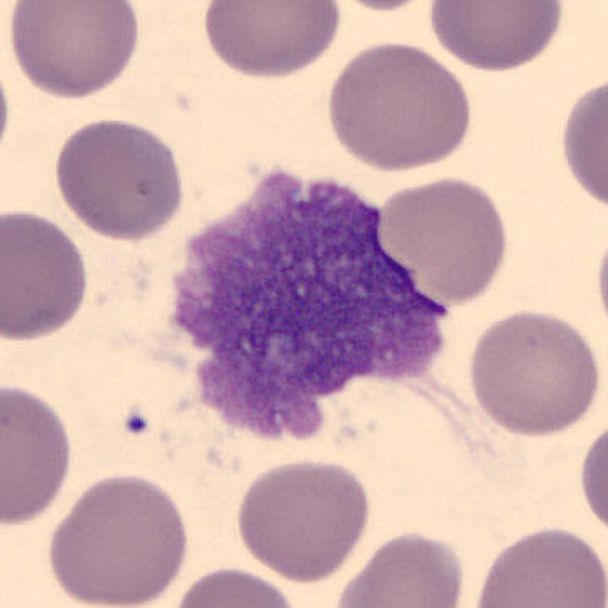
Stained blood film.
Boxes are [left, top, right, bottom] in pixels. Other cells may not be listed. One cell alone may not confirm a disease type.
[170, 171, 442, 439]: lysed cell